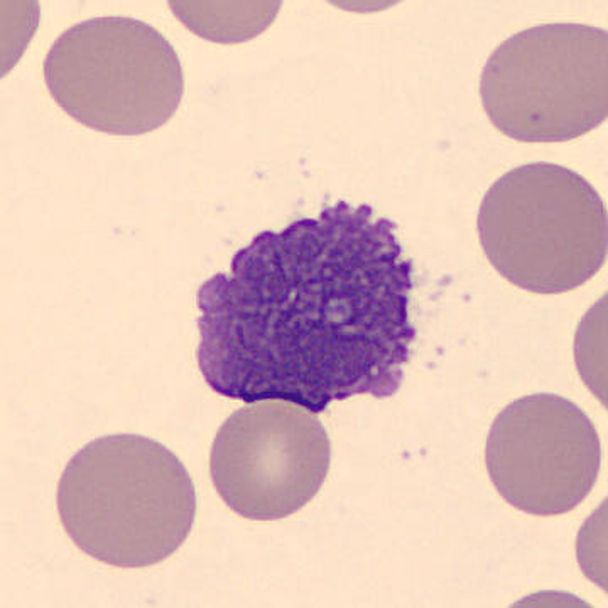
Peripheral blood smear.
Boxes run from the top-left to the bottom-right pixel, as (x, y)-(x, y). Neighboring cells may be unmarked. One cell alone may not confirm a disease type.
(193, 199)-(420, 416): lysed cell